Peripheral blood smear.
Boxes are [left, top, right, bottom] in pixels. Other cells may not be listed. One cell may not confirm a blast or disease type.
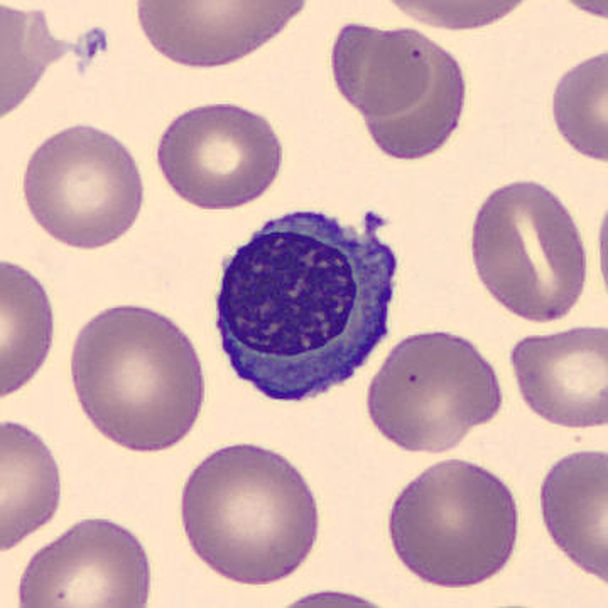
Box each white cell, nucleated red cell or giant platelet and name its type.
Erythroblast: [214, 206, 398, 402]